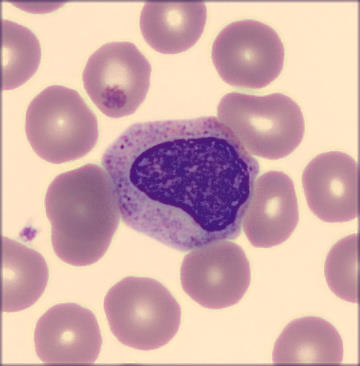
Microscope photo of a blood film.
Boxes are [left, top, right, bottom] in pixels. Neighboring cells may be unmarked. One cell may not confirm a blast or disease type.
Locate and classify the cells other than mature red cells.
Metamyelocyte: [100, 115, 255, 253]